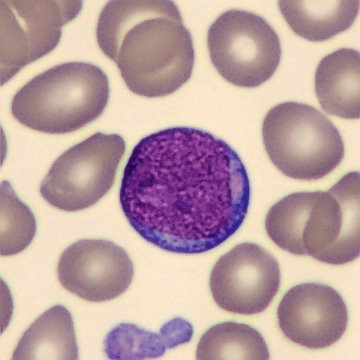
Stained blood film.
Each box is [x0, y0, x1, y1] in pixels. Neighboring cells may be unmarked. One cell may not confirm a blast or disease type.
Undifferentiated blast: [95, 318, 195, 359]
Undifferentiated blast: [116, 121, 253, 257]